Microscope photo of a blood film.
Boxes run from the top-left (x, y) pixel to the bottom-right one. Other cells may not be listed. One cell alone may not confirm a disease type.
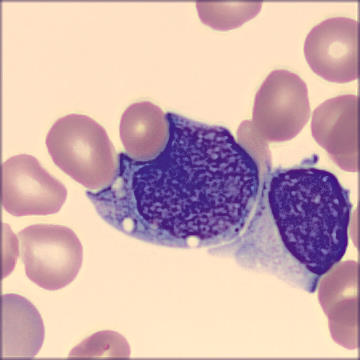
Lymphoblast: (89, 110) to (283, 260)
Lymphocyte: (256, 168) to (346, 291)